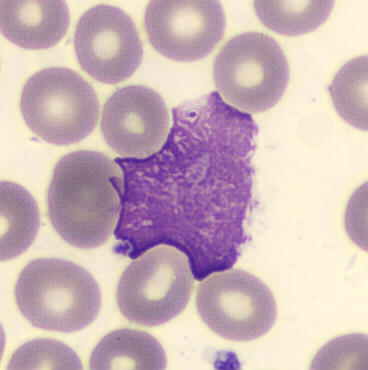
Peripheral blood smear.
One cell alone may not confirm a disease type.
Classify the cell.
This is a lysed cell.